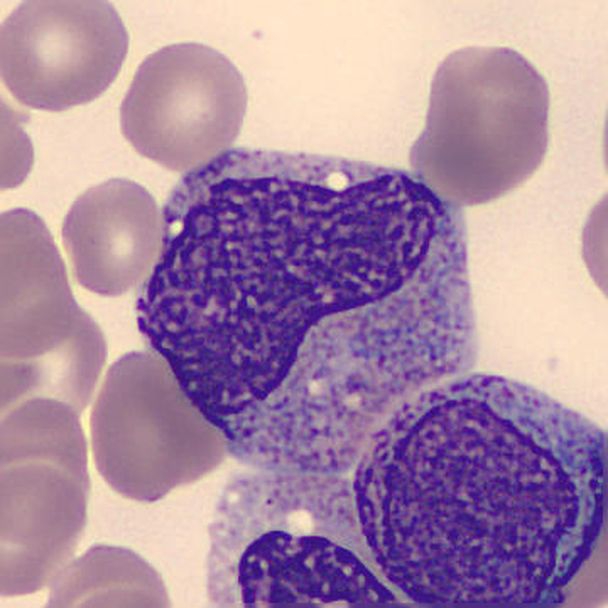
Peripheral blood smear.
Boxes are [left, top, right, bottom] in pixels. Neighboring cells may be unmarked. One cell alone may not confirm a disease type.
[139, 141, 475, 482]: promyelocyte